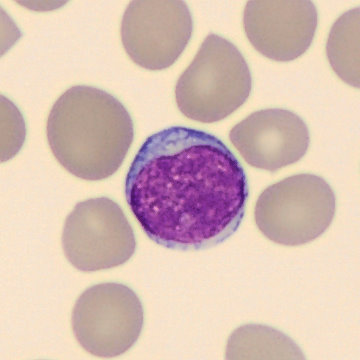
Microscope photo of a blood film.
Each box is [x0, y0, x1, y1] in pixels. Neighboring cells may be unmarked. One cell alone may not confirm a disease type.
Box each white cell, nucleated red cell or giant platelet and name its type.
Chronic lymphocytic leukemia cell: [123, 121, 250, 254]